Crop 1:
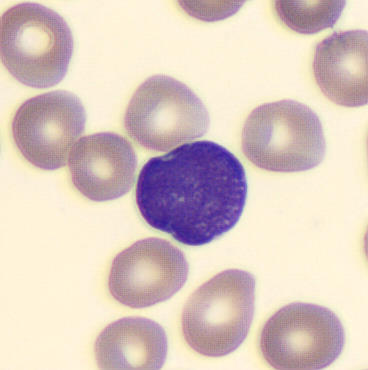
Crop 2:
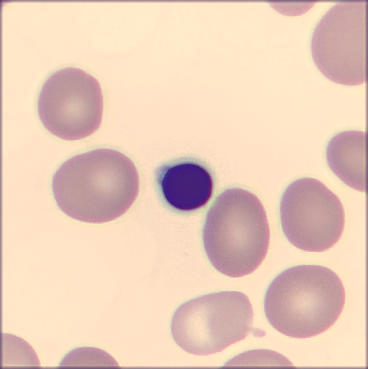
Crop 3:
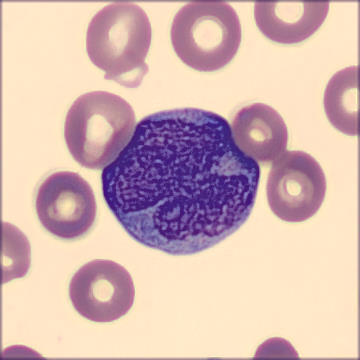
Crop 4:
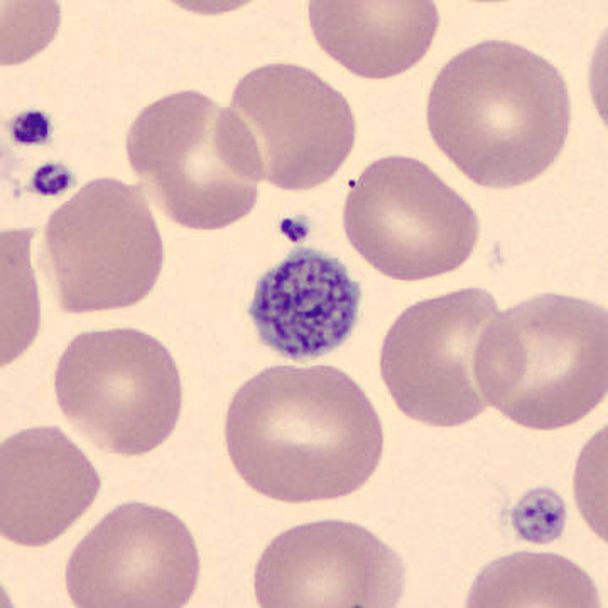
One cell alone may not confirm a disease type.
Stained blood films; one typed cell per picture, not always from one patient.
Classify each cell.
Crop 1: undifferentiated blast
Crop 2: erythroblast
Crop 3: acute promyelocytic leukemia (AML-M3) cell
Crop 4: giant platelet